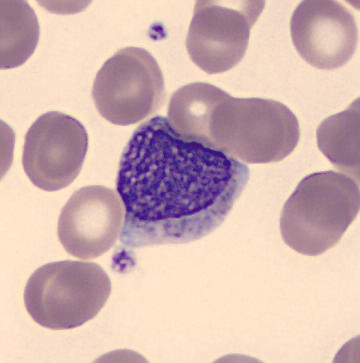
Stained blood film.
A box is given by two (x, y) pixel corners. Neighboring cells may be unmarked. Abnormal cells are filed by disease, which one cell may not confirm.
(112, 114)-(249, 247): myelocyte